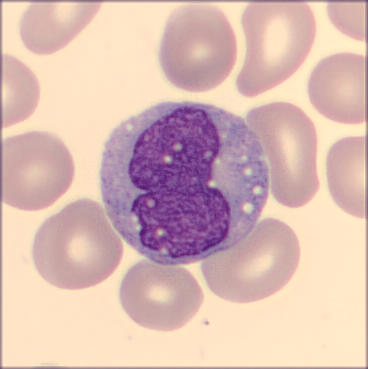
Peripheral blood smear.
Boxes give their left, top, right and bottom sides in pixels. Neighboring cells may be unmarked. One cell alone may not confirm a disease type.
left=98, top=98, right=266, bottom=266: monocyte